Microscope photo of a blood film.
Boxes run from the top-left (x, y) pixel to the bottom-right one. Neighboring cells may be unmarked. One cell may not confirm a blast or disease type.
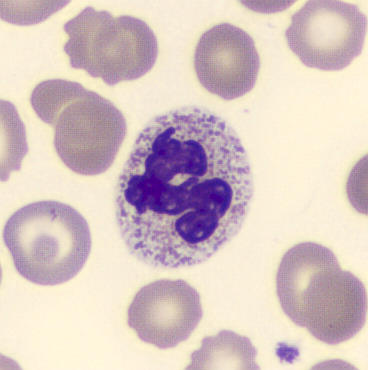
Neutrophil: (112, 105) to (257, 271)